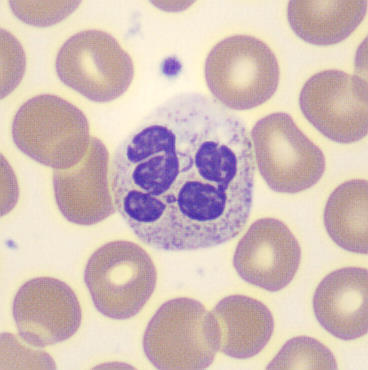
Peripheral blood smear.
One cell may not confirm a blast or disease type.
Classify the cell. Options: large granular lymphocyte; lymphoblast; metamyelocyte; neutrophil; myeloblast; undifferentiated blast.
Neutrophil.